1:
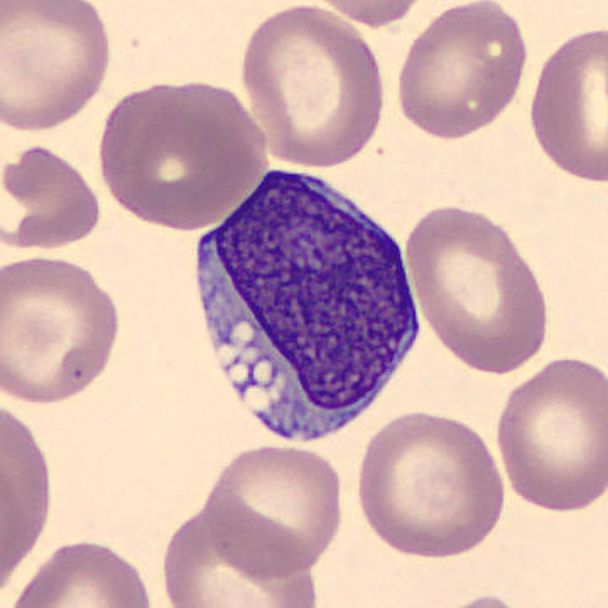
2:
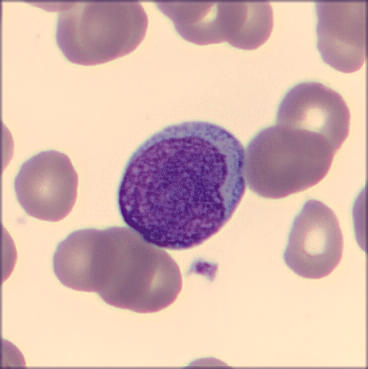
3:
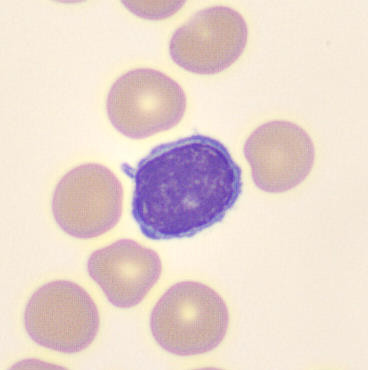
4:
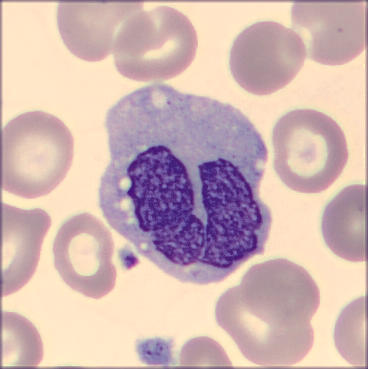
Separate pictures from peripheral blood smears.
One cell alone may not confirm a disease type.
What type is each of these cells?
1: myeloblast
2: myeloblast
3: lymphocyte
4: monocyte